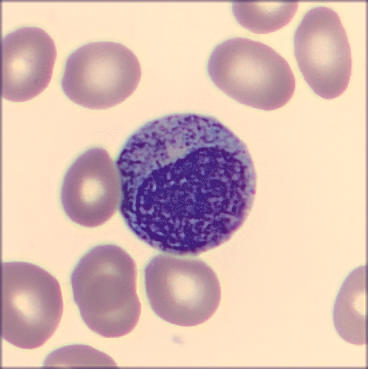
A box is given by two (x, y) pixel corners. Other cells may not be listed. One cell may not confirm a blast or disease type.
Blood smear, cell morphology.
(112, 108)-(257, 257): myelocyte